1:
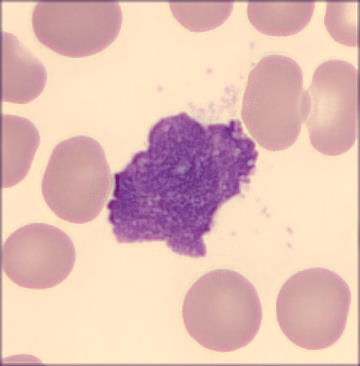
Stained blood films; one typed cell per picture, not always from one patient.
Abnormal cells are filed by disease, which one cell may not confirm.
Lysed cell.
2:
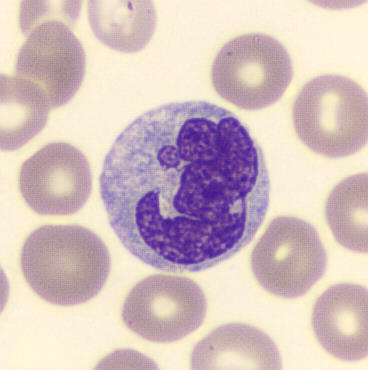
Monocyte.